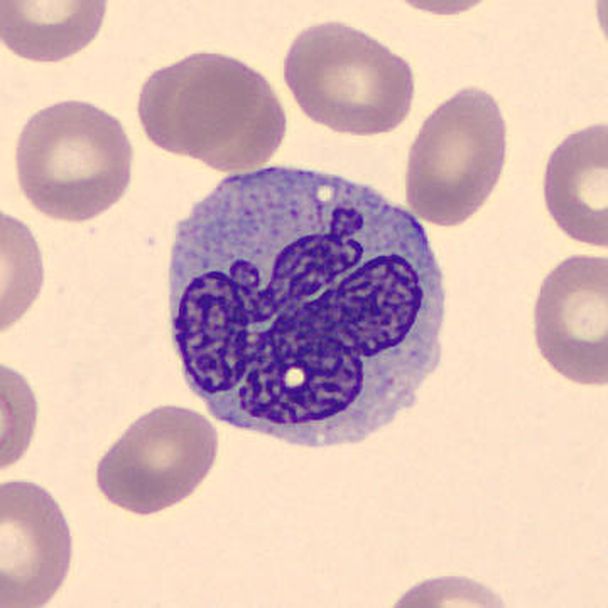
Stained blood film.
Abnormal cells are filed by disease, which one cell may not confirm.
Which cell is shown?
Monocyte.